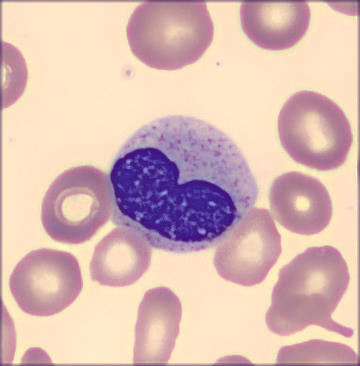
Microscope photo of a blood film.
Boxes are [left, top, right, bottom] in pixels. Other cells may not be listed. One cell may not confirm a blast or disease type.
Metamyelocyte: [106, 114, 258, 257]